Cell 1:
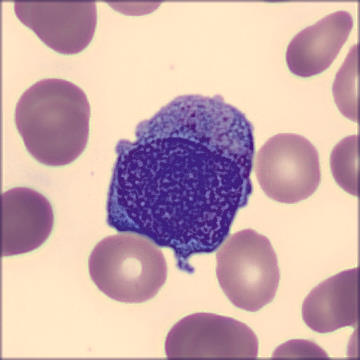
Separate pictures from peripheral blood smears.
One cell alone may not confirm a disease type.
Acute promyelocytic leukemia (AML-M3) cell.
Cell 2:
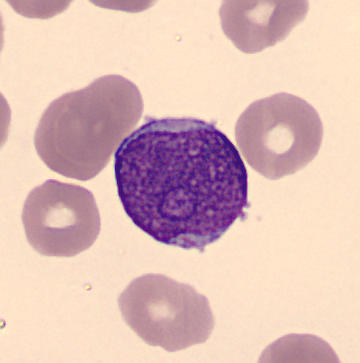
Monoblast.